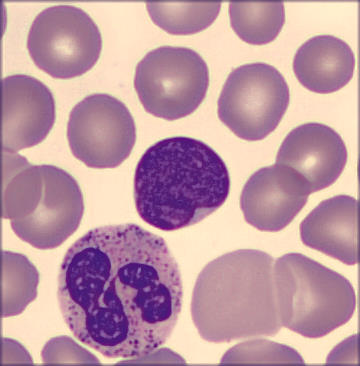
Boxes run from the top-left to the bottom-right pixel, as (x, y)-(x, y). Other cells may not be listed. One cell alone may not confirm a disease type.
Microscope photo of a blood film.
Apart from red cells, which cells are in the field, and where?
Neutrophil: (56, 214)-(189, 358)
Follicular lymphoma cell: (133, 128)-(231, 226)